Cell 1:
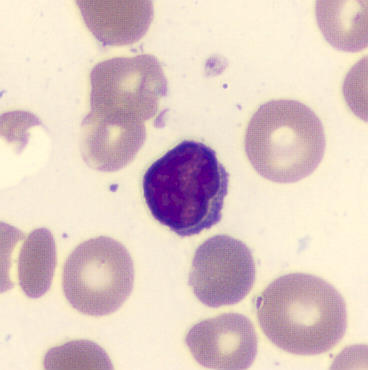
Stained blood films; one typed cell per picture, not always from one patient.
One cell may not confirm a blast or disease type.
Lymphocyte.
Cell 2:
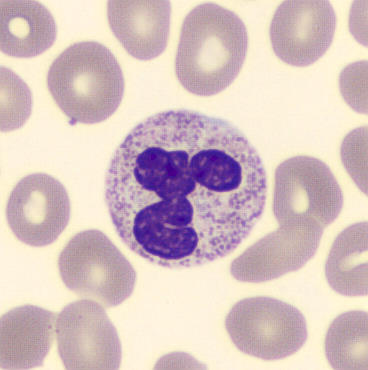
Neutrophil.
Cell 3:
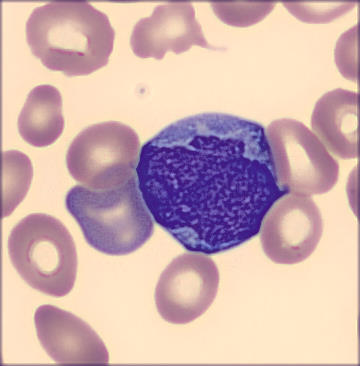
Undifferentiated blast.
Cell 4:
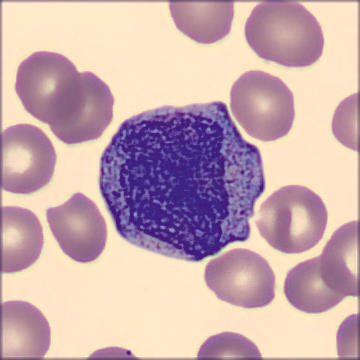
Acute promyelocytic leukemia (AML-M3) cell.
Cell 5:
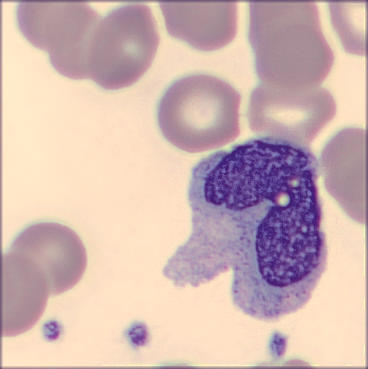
Monocyte.
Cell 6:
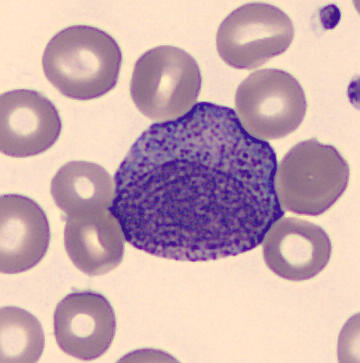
Promyelocyte.